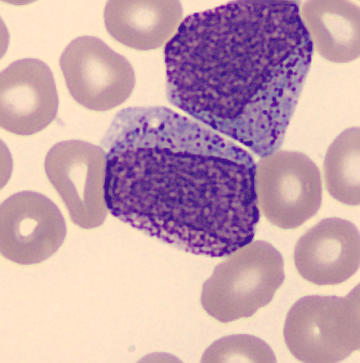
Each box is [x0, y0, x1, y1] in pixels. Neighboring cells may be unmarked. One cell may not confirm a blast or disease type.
Peripheral blood smear.
Promyelocyte: [100, 102, 259, 257]
Promyelocyte: [162, 0, 314, 157]